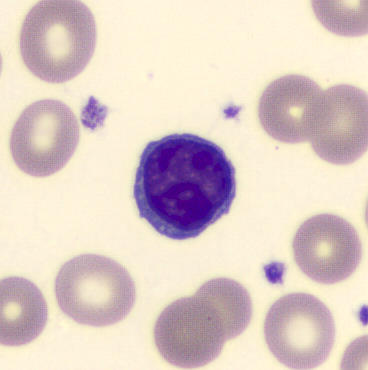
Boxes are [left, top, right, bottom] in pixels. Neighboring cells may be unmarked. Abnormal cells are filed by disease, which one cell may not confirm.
Stained blood film.
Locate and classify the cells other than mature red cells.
Lymphocyte: [131, 129, 239, 241]